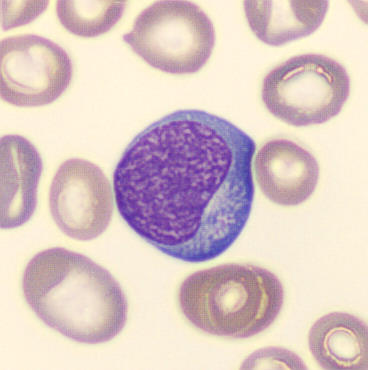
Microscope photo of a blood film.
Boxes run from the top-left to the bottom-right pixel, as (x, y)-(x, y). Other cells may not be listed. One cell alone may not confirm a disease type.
Hyperbasophilic/activated lymphocyte: (107, 105)-(258, 265)